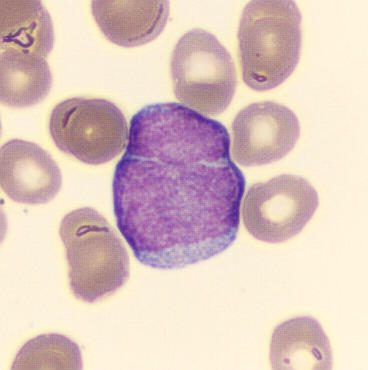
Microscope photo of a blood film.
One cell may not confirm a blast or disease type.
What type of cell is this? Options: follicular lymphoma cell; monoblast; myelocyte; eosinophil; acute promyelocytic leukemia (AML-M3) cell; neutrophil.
The cell is an acute promyelocytic leukemia (AML-M3) cell.